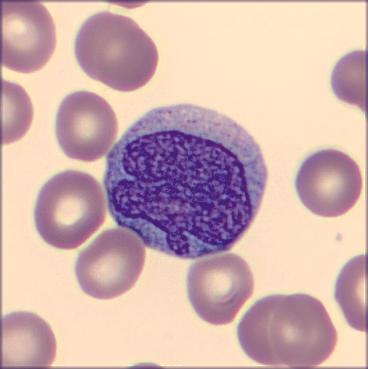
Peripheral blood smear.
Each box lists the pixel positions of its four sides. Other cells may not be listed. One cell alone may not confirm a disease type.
Monocyte: left=103, top=101, right=268, bottom=260